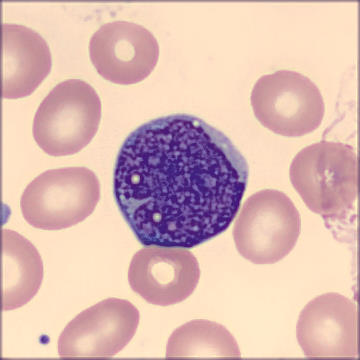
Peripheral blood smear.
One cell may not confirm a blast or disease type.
This is an undifferentiated blast.